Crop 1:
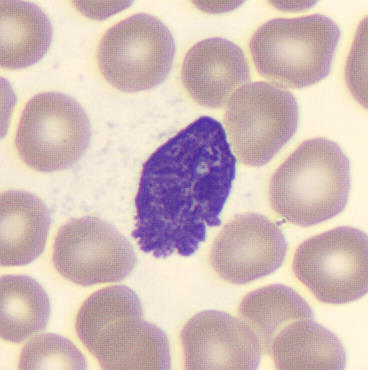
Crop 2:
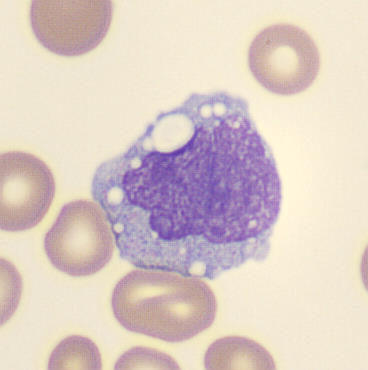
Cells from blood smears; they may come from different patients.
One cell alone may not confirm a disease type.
Crop 1: lysed cell
Crop 2: monocyte